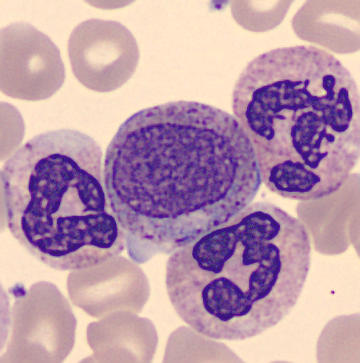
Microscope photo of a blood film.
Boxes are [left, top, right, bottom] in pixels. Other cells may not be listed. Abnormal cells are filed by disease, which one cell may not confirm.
Myelocyte: [102, 98, 261, 259]